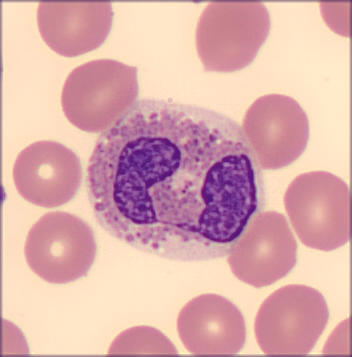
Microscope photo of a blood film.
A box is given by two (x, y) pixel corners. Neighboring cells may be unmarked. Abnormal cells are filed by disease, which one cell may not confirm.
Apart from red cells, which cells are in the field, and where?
Eosinophil: (86, 96)-(260, 265)